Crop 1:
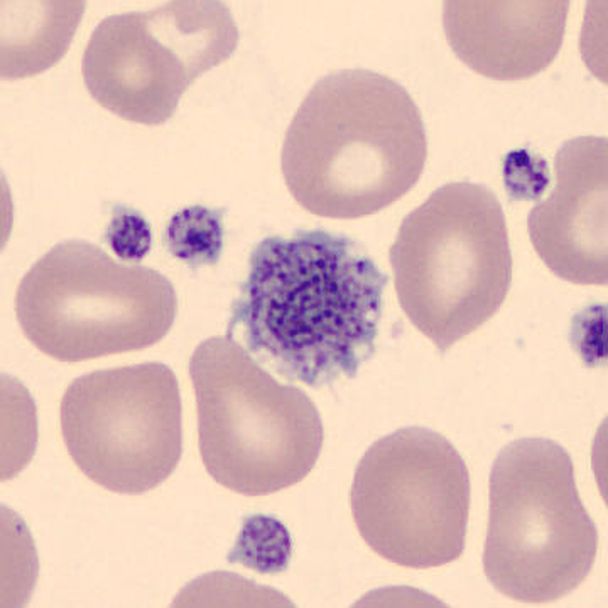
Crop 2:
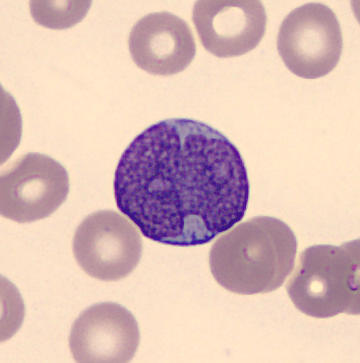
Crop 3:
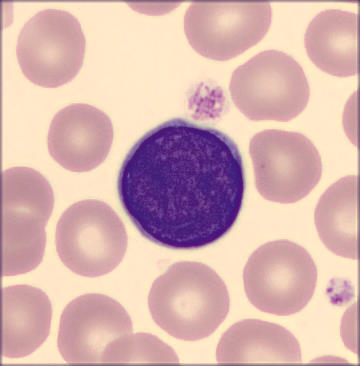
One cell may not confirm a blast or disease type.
Stained blood films; one typed cell per picture, not always from one patient.
Crop 1: giant platelet
Crop 2: myeloblast
Crop 3: lymphocyte